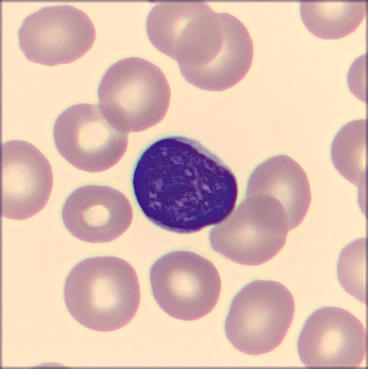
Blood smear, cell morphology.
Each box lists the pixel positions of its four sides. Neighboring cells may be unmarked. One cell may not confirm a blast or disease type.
left=129, top=133, right=238, bottom=234: chronic lymphocytic leukemia cell